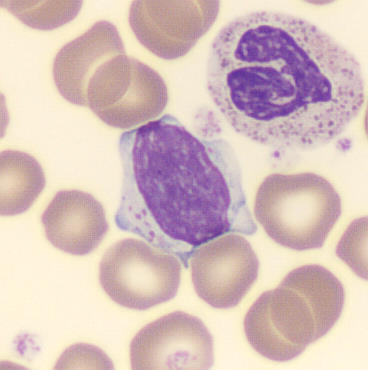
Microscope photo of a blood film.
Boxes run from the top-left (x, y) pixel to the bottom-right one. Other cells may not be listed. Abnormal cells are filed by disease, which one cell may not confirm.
(114, 111) to (246, 251): large granular lymphocyte